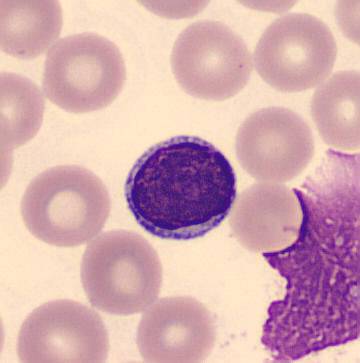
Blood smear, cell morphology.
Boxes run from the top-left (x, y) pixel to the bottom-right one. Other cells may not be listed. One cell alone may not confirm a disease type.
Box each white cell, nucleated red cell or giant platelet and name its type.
Chronic lymphocytic leukemia cell: (123, 133) to (237, 242)
Lysed cell: (274, 142) to (360, 352)